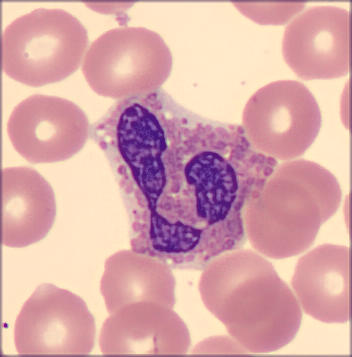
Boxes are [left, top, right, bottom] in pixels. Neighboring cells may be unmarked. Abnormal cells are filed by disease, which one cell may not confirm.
Peripheral blood smear.
Eosinophil: [94, 87, 269, 274]